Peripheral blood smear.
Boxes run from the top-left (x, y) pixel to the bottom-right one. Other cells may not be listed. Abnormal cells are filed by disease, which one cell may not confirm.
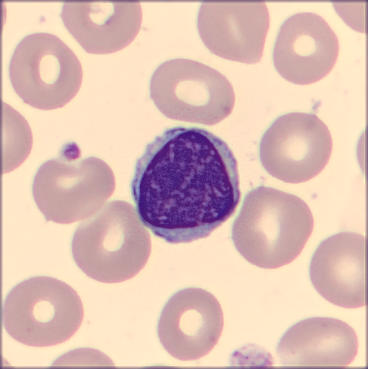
Chronic lymphocytic leukemia cell: (130, 124) to (241, 244)